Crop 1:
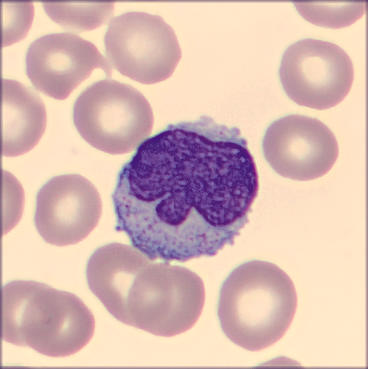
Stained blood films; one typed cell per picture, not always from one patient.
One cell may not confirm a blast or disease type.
Large granular lymphocyte.
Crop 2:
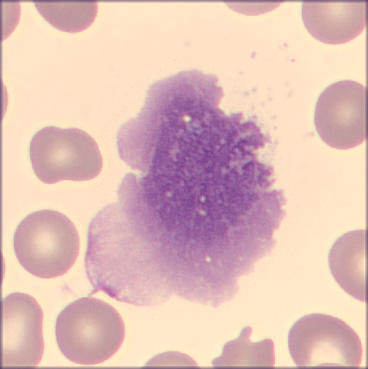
Lysed cell.